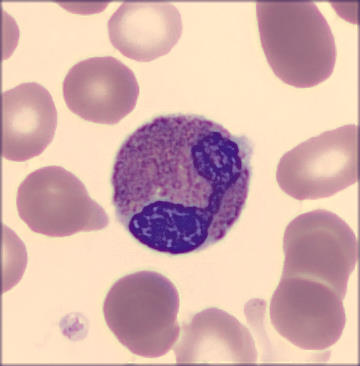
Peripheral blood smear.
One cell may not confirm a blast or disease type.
Eosinophil.